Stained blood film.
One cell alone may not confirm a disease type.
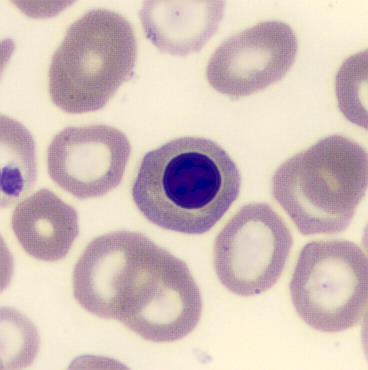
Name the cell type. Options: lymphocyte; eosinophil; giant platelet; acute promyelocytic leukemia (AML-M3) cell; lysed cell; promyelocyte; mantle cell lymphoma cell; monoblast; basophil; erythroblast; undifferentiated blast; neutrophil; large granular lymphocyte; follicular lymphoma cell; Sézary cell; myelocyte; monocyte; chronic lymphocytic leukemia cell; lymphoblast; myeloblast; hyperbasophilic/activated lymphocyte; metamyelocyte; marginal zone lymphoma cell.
Erythroblast.